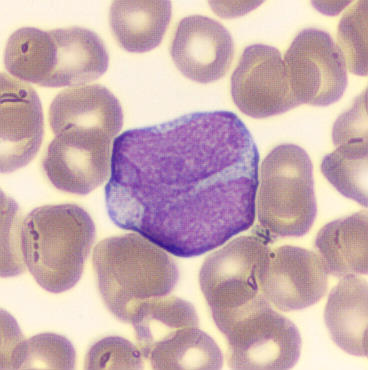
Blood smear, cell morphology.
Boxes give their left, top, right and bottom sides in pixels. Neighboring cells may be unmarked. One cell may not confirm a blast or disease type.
Acute promyelocytic leukemia (AML-M3) cell: left=102, top=105, right=262, bottom=258